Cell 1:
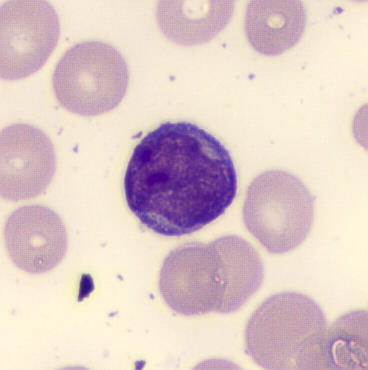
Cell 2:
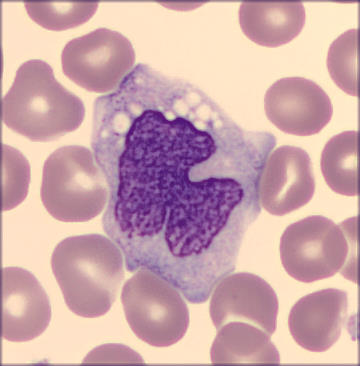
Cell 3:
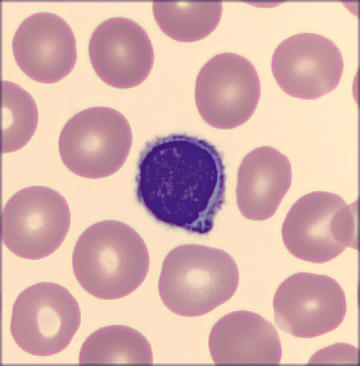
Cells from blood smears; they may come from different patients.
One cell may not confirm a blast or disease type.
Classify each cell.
Cell 1: lymphoblast
Cell 2: monocyte
Cell 3: lymphocyte